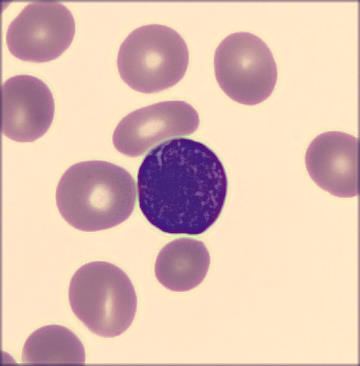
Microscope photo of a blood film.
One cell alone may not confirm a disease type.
Classified as a follicular lymphoma cell.